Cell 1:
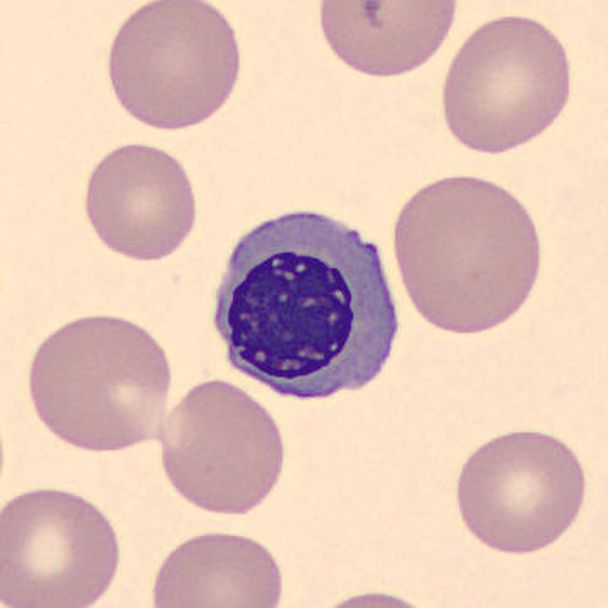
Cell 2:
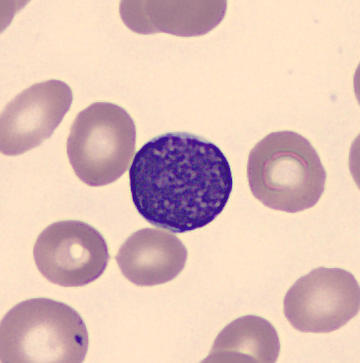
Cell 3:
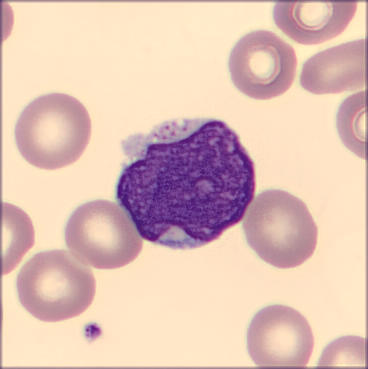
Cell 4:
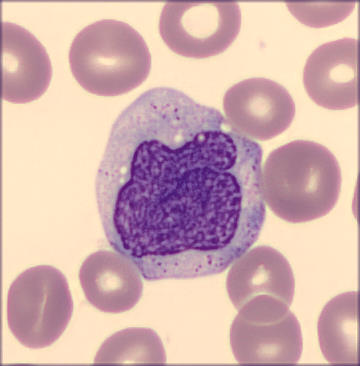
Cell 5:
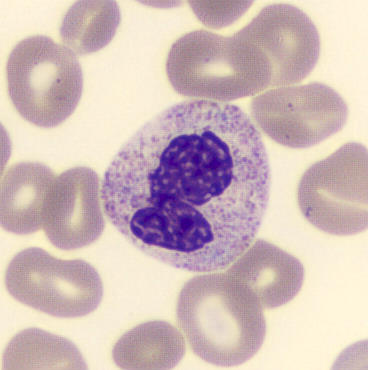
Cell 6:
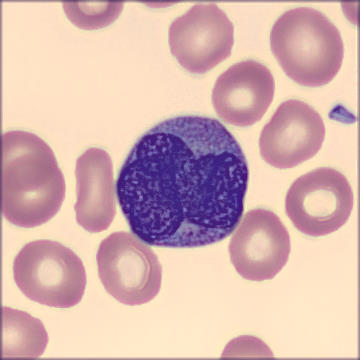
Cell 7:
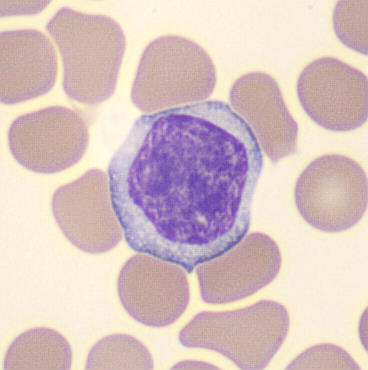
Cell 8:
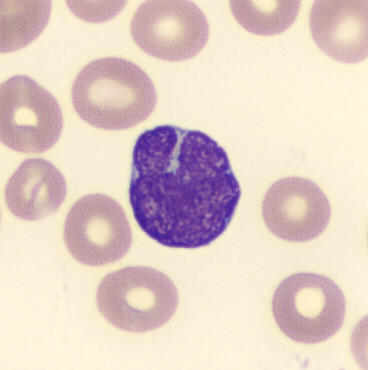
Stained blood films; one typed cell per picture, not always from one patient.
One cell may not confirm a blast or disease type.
Cell 1: erythroblast
Cell 2: lymphoblast
Cell 3: lymphoblast
Cell 4: monocyte
Cell 5: neutrophil
Cell 6: acute promyelocytic leukemia (AML-M3) cell
Cell 7: chronic lymphocytic leukemia cell
Cell 8: mantle cell lymphoma cell